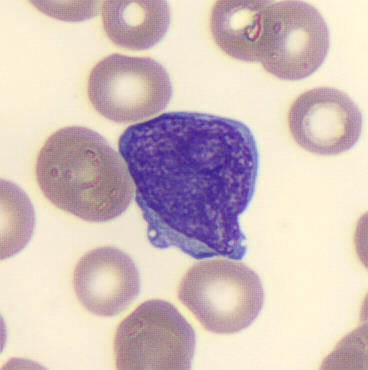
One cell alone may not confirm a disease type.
Stained blood film.
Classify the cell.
The cell is a lymphoblast.